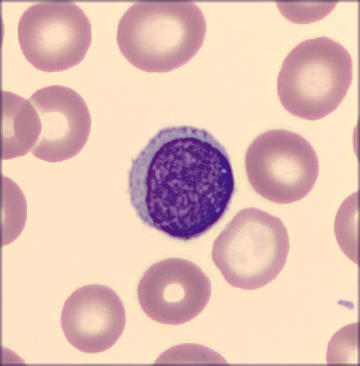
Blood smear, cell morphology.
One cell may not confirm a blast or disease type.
Chronic lymphocytic leukemia cell.